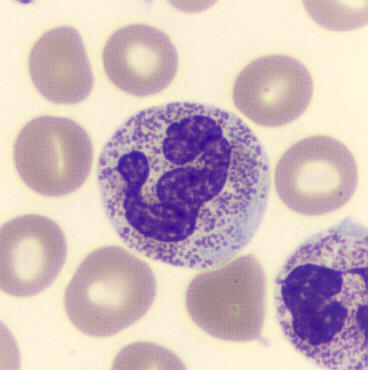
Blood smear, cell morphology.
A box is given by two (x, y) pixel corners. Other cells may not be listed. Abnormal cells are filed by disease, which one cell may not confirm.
(95, 96)-(269, 270): neutrophil